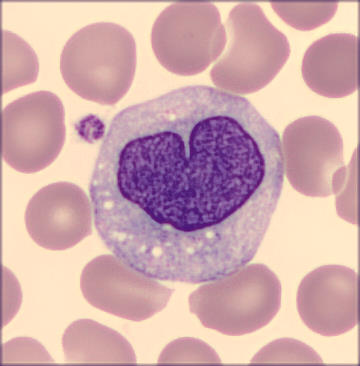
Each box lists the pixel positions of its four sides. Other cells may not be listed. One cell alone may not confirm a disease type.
Stained blood film.
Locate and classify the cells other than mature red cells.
Monocyte: left=88, top=82, right=282, bottom=285